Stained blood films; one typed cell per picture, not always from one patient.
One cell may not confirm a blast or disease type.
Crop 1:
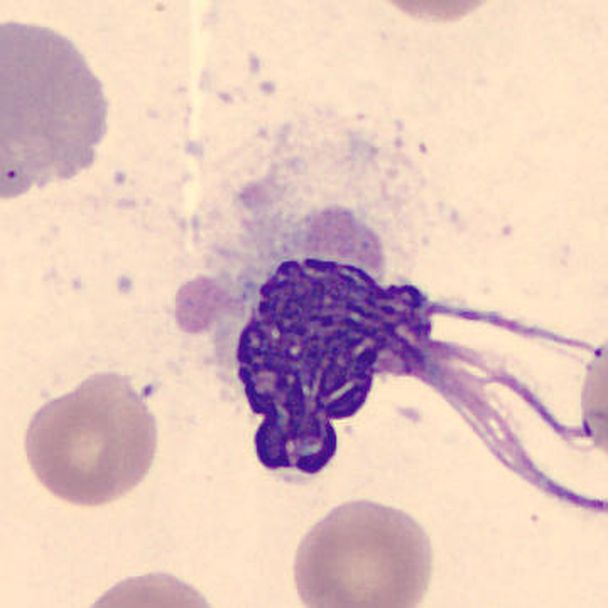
Lysed cell.
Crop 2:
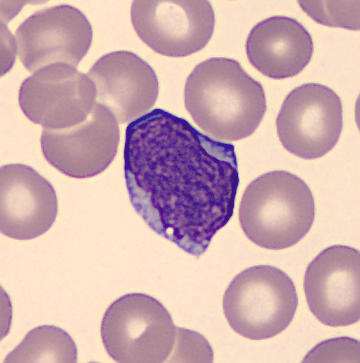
Lymphoblast.
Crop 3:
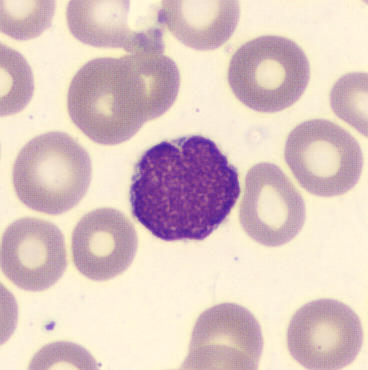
Mantle cell lymphoma cell.
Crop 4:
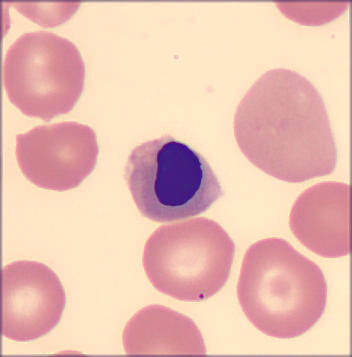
Erythroblast.